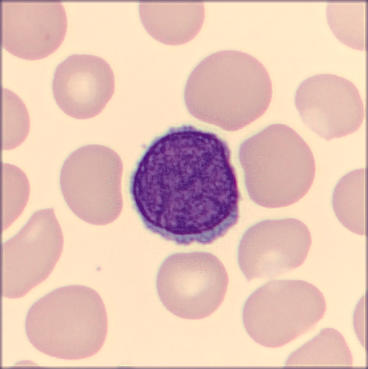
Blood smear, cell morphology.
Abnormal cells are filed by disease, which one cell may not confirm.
Classified as a Sézary cell.